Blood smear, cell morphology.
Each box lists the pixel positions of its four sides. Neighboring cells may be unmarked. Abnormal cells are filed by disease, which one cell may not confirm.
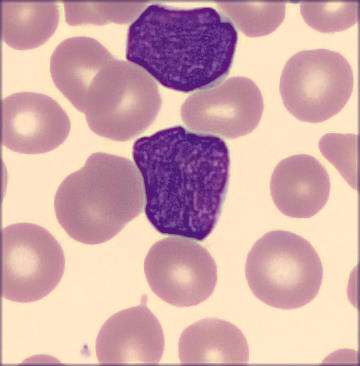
Follicular lymphoma cell: left=125, top=2, right=240, bottom=92
Follicular lymphoma cell: left=132, top=125, right=230, bottom=239